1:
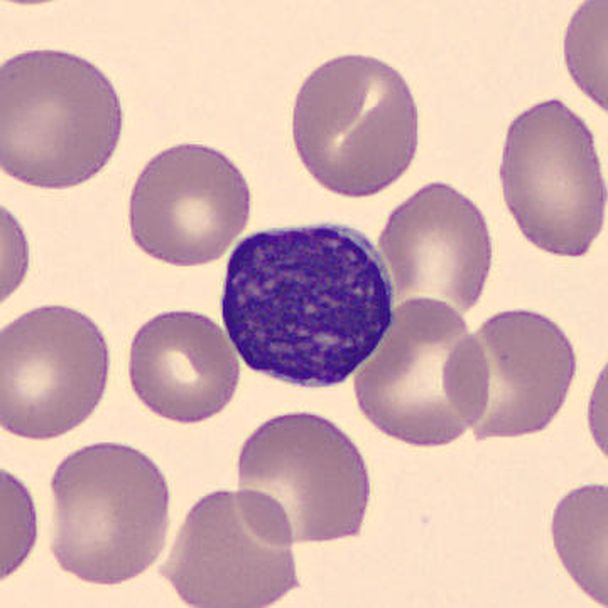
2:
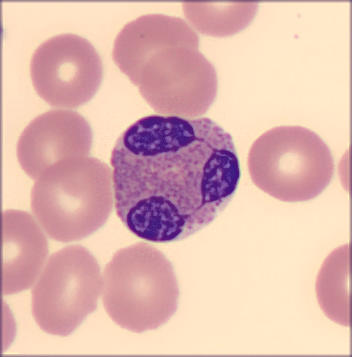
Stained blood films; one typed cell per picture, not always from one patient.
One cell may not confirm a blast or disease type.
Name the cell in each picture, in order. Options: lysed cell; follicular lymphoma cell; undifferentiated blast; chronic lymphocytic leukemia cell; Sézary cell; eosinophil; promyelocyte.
1: chronic lymphocytic leukemia cell
2: eosinophil